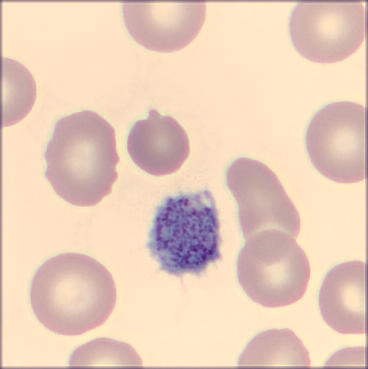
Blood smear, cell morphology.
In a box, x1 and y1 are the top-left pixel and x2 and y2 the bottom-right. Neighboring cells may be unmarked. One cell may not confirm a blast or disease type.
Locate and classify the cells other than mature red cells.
Giant platelet: x1=145 y1=189 x2=224 y2=277